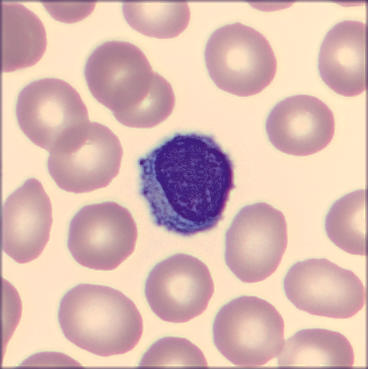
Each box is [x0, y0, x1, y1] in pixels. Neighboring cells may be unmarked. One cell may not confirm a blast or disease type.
Microscope photo of a blood film.
[136, 128, 234, 237]: lymphocyte